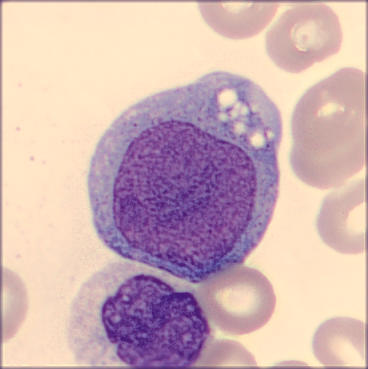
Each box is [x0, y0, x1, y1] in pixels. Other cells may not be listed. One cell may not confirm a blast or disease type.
Microscope photo of a blood film.
[86, 69, 282, 287]: monoblast